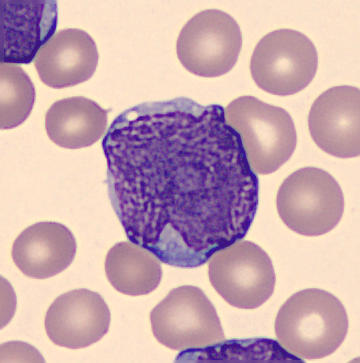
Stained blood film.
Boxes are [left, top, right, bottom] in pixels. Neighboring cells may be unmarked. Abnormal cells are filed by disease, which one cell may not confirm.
Lymphoblast: [100, 95, 258, 269]